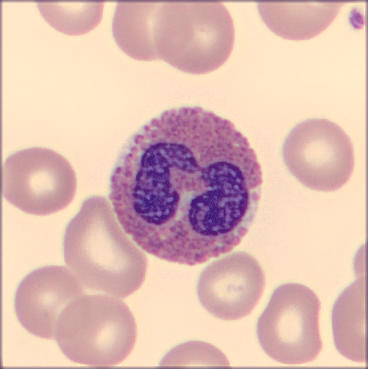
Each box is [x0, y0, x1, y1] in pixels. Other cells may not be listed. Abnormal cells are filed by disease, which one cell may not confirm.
Blood smear, cell morphology.
Eosinophil: [108, 106, 263, 267]